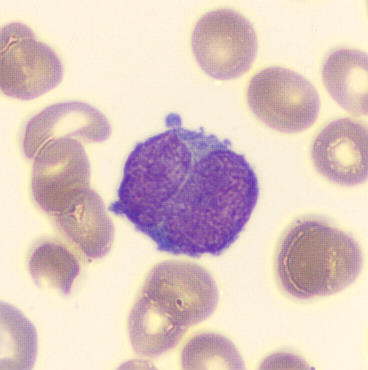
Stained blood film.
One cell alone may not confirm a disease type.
Acute promyelocytic leukemia (AML-M3) cell.